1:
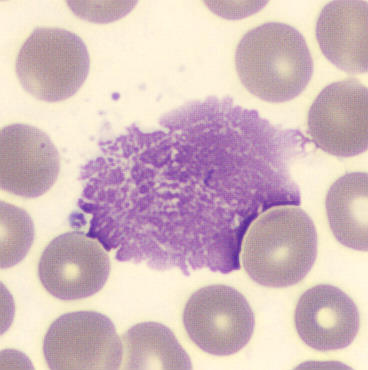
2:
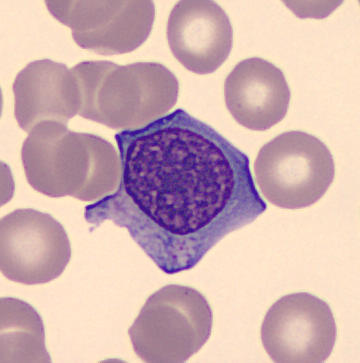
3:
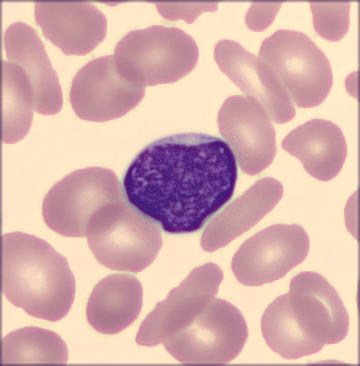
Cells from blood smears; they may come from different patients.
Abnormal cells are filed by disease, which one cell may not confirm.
1: lysed cell
2: hyperbasophilic/activated lymphocyte
3: lymphoblast